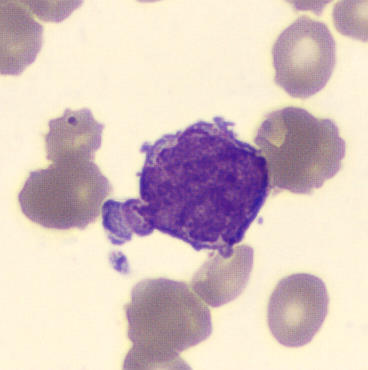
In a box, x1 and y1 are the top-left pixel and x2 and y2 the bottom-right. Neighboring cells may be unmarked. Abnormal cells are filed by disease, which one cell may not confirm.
Stained blood film.
x1=137 y1=115 x2=270 y2=252: acute promyelocytic leukemia (AML-M3) cell